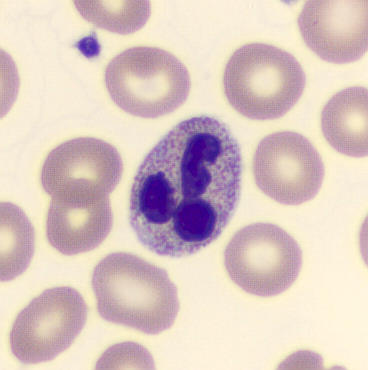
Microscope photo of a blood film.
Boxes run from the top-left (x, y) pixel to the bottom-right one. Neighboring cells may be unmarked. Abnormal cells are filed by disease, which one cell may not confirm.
Neutrophil: (126, 114) to (246, 261)